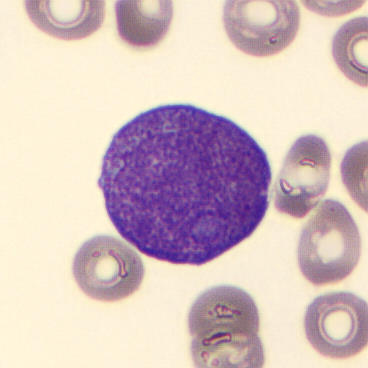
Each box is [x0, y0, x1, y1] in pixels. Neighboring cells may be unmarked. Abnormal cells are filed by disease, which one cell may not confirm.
Microscope photo of a blood film.
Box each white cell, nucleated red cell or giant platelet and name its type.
Acute promyelocytic leukemia (AML-M3) cell: [95, 99, 275, 269]